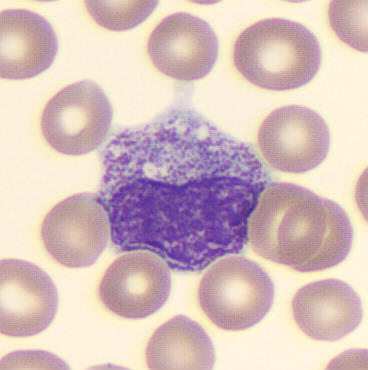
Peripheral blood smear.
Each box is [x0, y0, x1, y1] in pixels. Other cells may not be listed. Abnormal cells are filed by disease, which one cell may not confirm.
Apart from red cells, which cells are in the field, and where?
Metamyelocyte: [91, 102, 268, 277]